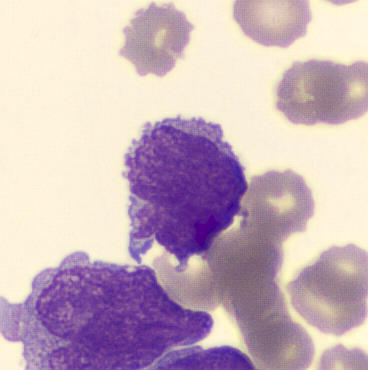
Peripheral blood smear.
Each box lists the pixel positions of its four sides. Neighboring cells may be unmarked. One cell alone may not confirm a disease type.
left=8, top=248, right=209, bottom=366: acute promyelocytic leukemia (AML-M3) cell
left=120, top=114, right=249, bottom=259: acute promyelocytic leukemia (AML-M3) cell